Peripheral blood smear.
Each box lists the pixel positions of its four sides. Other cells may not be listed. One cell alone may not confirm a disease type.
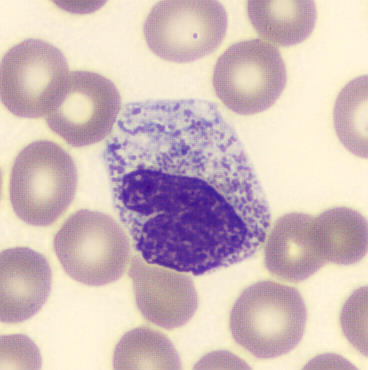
Metamyelocyte: left=99, top=96, right=274, bottom=279